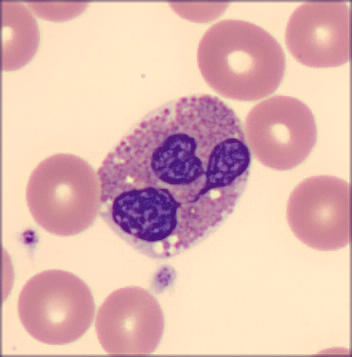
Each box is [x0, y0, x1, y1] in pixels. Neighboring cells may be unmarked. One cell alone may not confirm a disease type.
Peripheral blood smear.
Eosinophil: [98, 94, 252, 261]